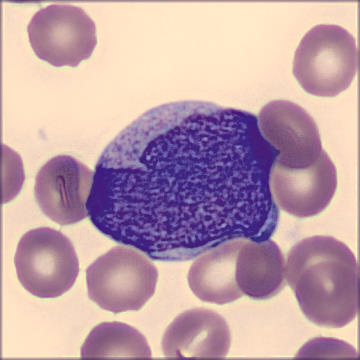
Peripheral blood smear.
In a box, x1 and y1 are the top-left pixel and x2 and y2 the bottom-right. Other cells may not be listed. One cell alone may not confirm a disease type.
Acute promyelocytic leukemia (AML-M3) cell: x1=86 y1=97 x2=280 y2=264